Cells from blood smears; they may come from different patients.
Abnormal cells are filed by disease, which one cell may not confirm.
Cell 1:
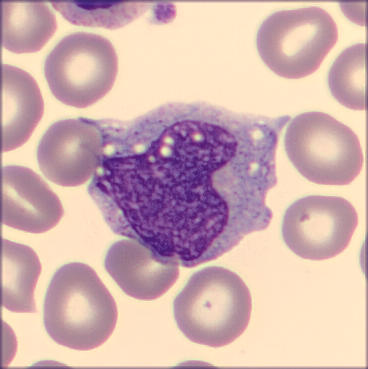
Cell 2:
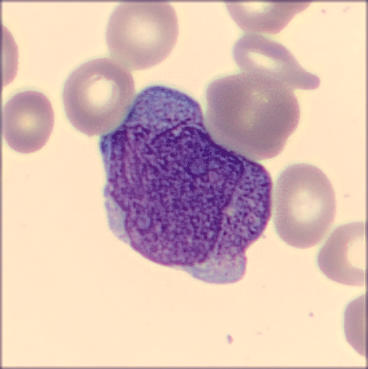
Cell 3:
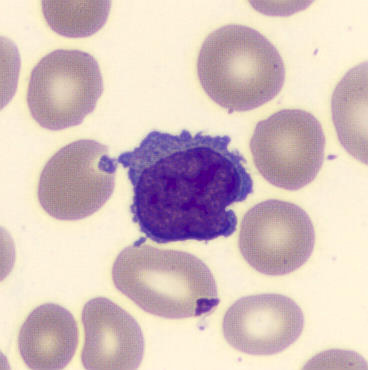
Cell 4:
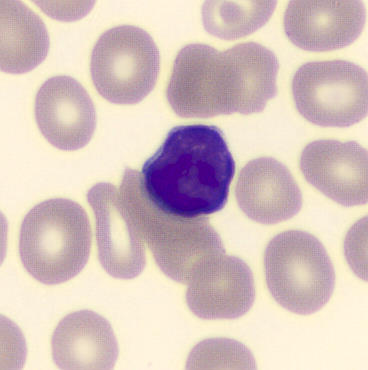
Cell 1: monocyte
Cell 2: acute promyelocytic leukemia (AML-M3) cell
Cell 3: lymphocyte
Cell 4: chronic lymphocytic leukemia cell